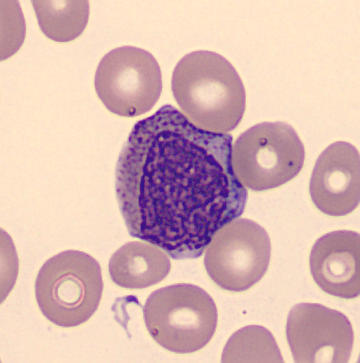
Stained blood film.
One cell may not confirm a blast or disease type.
Classified as a myelocyte.